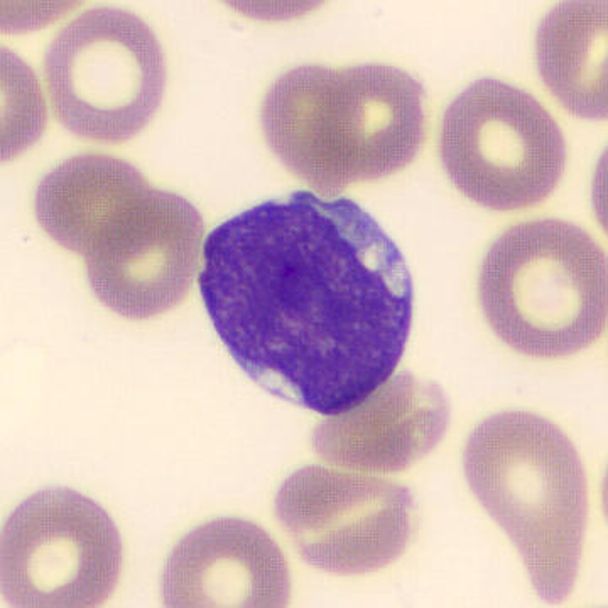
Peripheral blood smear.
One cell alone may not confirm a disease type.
Undifferentiated blast.